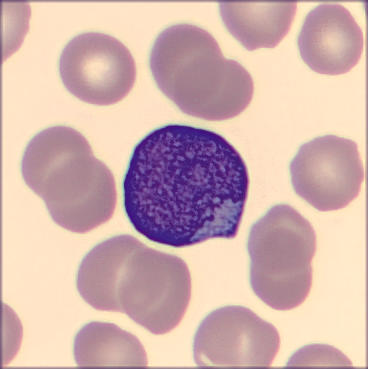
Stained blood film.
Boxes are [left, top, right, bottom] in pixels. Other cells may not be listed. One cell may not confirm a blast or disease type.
[121, 122, 250, 249]: myeloblast